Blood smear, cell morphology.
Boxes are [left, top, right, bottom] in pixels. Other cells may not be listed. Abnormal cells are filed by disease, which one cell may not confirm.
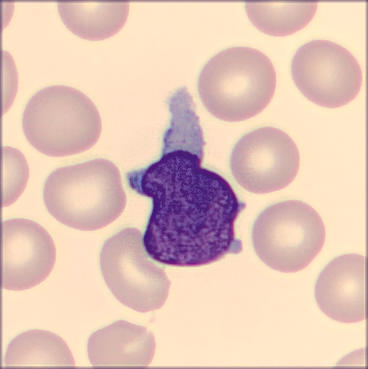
Sézary cell: [124, 84, 244, 269]